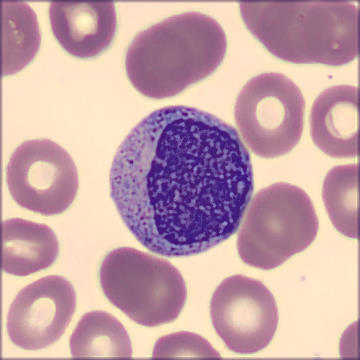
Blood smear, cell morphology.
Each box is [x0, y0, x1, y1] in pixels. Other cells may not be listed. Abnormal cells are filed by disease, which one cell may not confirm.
[108, 104, 255, 258]: acute promyelocytic leukemia (AML-M3) cell